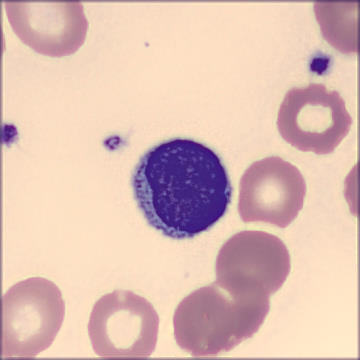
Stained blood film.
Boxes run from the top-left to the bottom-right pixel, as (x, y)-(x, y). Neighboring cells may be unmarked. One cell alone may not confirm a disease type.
(131, 134)-(233, 240): large granular lymphocyte